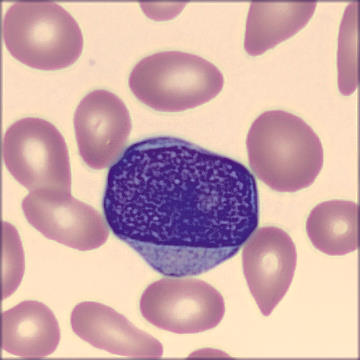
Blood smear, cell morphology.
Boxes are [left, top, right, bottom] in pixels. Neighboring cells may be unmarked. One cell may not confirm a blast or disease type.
Undifferentiated blast: [100, 132, 260, 277]